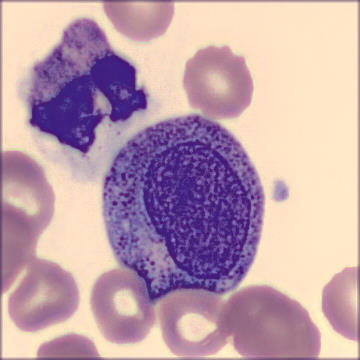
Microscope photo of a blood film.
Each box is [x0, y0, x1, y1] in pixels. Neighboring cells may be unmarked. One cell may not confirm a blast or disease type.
[99, 115, 265, 304]: promyelocyte